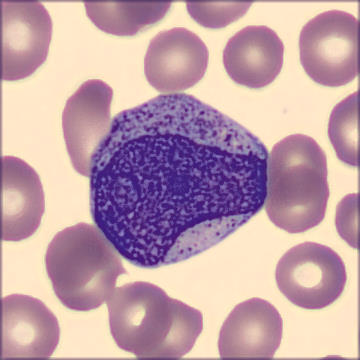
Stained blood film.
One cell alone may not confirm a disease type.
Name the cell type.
This is an acute promyelocytic leukemia (AML-M3) cell.